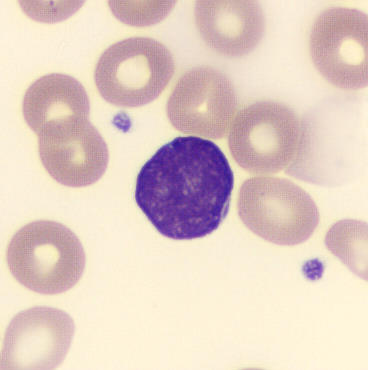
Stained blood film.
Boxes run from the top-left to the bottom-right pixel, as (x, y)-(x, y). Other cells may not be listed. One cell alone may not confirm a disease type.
Mantle cell lymphoma cell: (133, 135)-(235, 242)